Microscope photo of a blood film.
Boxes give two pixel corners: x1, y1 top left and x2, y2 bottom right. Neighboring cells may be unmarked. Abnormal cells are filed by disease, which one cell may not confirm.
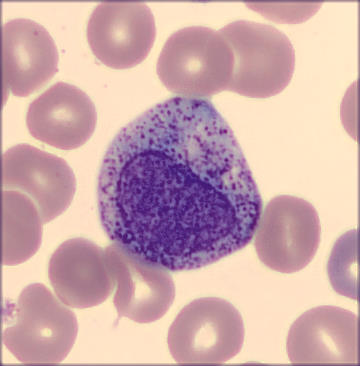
Myelocyte: x1=93 y1=96 x2=262 y2=273